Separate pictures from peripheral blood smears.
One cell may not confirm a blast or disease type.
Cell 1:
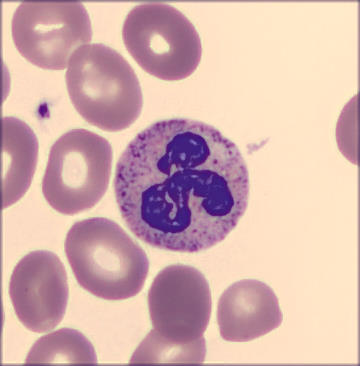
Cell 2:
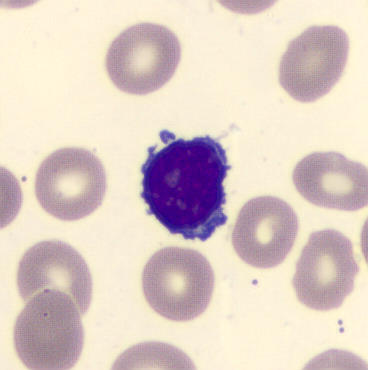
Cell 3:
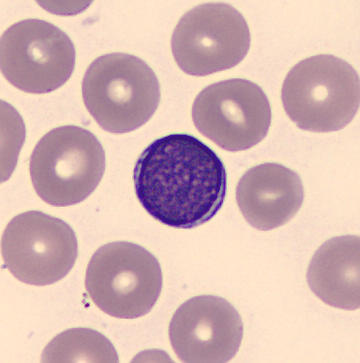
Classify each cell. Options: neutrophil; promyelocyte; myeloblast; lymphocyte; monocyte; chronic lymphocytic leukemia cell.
Cell 1: neutrophil
Cell 2: lymphocyte
Cell 3: chronic lymphocytic leukemia cell